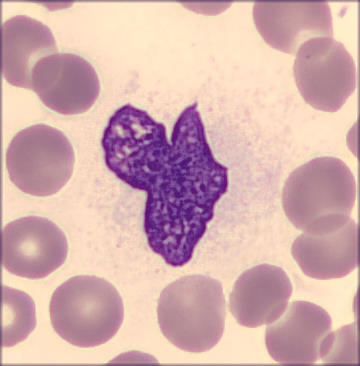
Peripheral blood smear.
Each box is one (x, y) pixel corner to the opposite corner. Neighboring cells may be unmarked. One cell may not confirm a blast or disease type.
Lysed cell: (99, 74) to (228, 266)